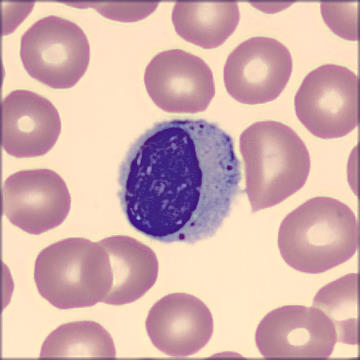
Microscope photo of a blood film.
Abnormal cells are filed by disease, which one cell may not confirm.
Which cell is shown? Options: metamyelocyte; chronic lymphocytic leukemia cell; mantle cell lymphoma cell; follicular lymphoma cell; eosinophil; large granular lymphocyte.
Large granular lymphocyte.